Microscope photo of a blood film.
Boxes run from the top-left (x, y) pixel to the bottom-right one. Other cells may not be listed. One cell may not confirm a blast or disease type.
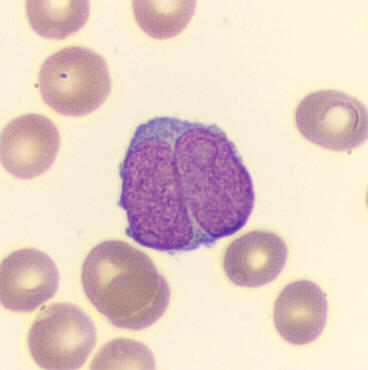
Acute promyelocytic leukemia (AML-M3) cell: (114, 113) to (257, 257)